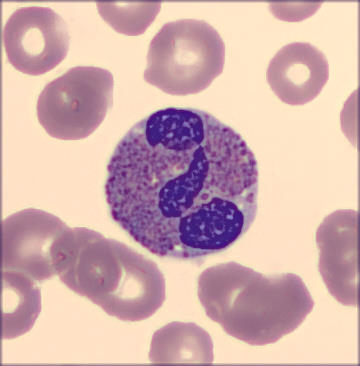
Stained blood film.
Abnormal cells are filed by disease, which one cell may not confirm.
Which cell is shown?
This is an eosinophil.